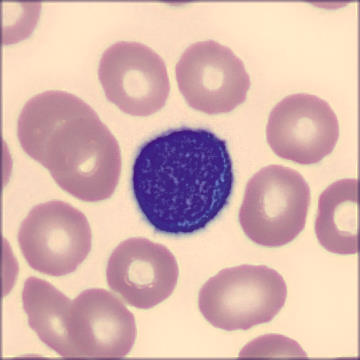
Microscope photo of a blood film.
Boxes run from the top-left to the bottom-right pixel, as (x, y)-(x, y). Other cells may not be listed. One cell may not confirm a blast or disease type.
(129, 123)-(237, 236): lymphocyte